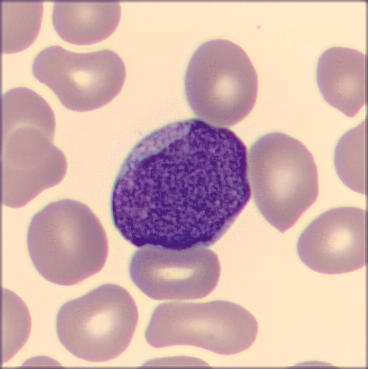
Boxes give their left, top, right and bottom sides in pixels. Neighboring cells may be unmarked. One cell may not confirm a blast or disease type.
Peripheral blood smear.
Myeloblast: left=106, top=116, right=251, bottom=254